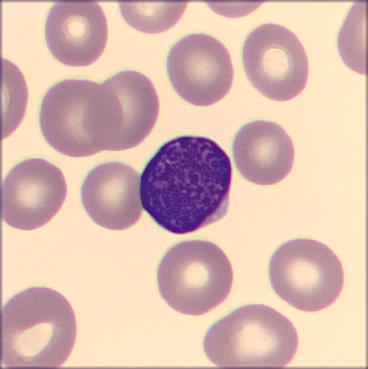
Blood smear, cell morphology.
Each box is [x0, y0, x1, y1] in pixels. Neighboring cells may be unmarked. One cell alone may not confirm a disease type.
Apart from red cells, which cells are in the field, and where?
Lymphoblast: [138, 133, 232, 235]